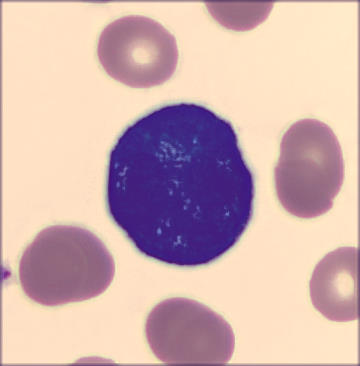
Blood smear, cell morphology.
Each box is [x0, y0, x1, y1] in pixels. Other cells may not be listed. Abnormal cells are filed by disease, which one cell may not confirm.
Hyperbasophilic/activated lymphocyte: [101, 100, 256, 269]